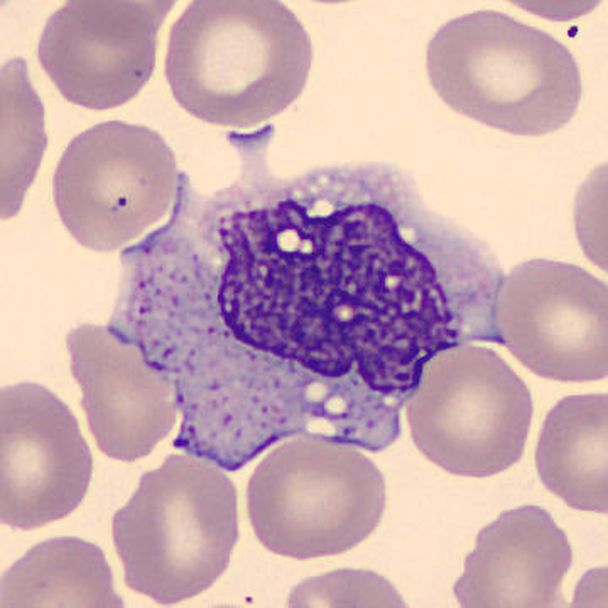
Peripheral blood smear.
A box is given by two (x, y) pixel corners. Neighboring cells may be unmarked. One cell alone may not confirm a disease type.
Monocyte: (118, 159)-(502, 470)